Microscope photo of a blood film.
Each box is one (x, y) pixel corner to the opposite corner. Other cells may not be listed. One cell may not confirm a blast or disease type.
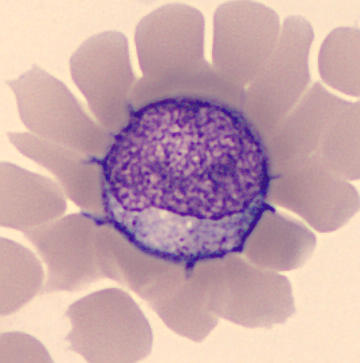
(95, 58) to (270, 290): monocyte